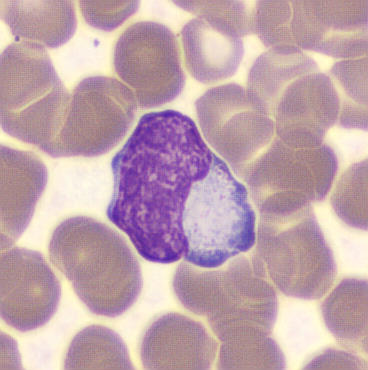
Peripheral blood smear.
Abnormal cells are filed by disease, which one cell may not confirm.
Cell type: hyperbasophilic/activated lymphocyte.